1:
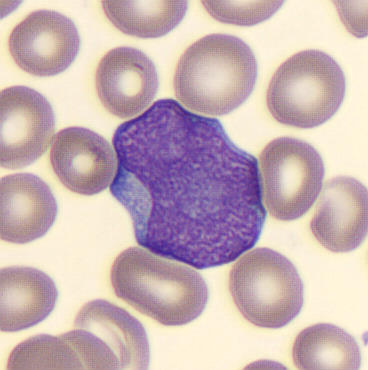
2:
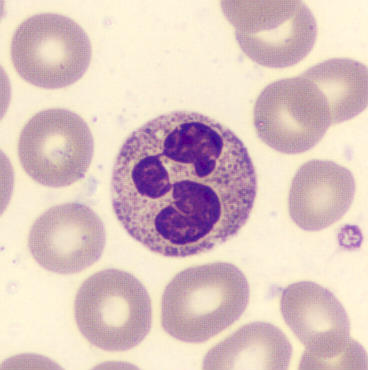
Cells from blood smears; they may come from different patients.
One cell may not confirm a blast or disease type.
1: myeloblast
2: neutrophil